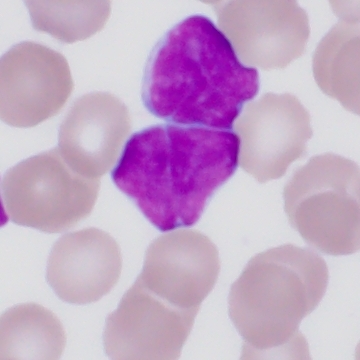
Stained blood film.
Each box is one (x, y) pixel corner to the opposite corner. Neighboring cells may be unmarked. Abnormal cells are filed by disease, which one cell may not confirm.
Follicular lymphoma cell: (112, 122) to (239, 231)
Follicular lymphoma cell: (141, 13) to (257, 128)